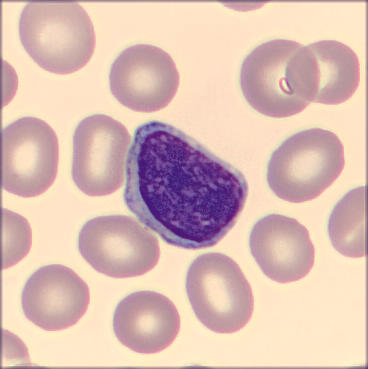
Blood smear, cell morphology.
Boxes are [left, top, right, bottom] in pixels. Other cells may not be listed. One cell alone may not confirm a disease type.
Chronic lymphocytic leukemia cell: [122, 120, 248, 250]